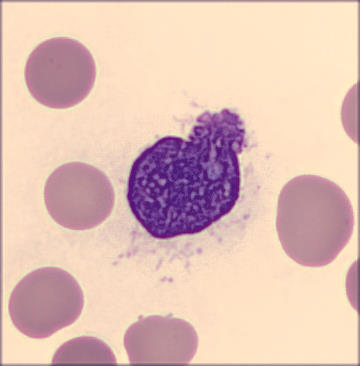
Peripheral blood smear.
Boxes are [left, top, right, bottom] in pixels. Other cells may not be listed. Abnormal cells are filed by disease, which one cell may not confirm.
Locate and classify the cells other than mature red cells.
Lysed cell: [125, 107, 253, 261]